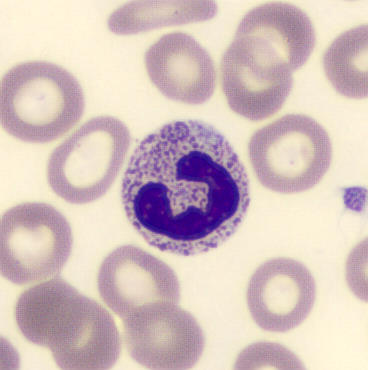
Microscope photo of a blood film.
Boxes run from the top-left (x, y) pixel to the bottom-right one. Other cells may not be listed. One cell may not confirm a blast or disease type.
Neutrophil: (120, 116) to (253, 260)